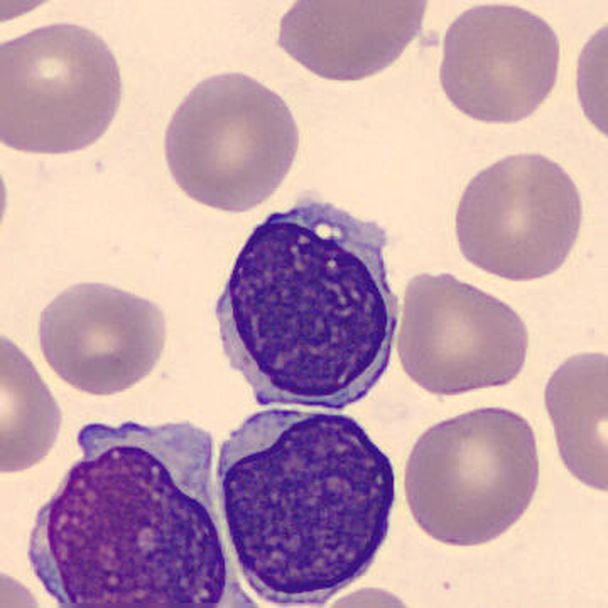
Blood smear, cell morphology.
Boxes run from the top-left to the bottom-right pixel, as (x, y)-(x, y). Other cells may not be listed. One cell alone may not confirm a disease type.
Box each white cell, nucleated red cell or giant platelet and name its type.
Marginal zone lymphoma cell: (30, 414)-(230, 608)
Marginal zone lymphoma cell: (214, 404)-(399, 605)
Marginal zone lymphoma cell: (215, 196)-(399, 415)
3 cells are marked: marginal zone lymphoma cell (3).